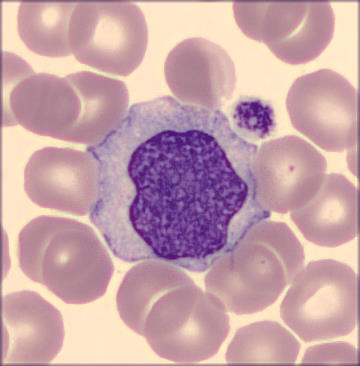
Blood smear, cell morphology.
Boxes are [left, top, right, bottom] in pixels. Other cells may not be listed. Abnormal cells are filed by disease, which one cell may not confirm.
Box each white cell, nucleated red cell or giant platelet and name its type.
Monocyte: [86, 97, 259, 275]